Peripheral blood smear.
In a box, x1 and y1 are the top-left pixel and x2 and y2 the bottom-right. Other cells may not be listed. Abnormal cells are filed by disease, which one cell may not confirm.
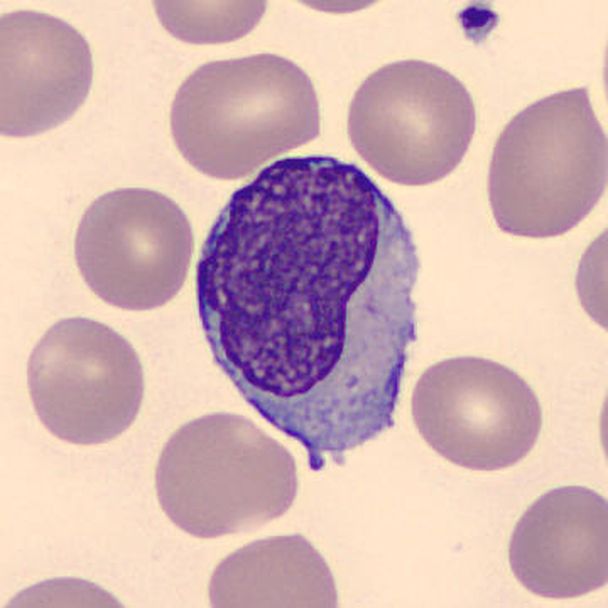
x1=192 y1=147 x2=423 y2=470: marginal zone lymphoma cell